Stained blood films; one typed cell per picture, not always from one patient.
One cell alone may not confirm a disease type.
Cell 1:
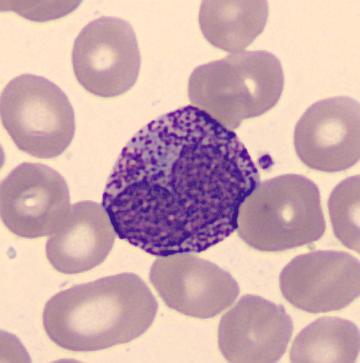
Metamyelocyte.
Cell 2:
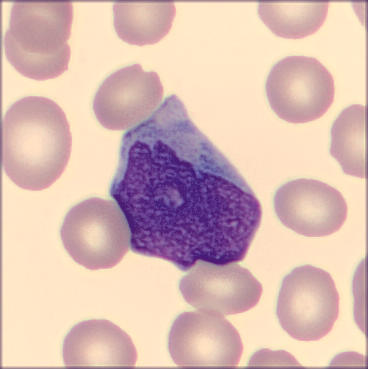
Lymphoblast.
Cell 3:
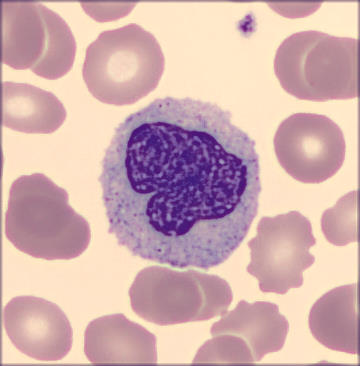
Monocyte.